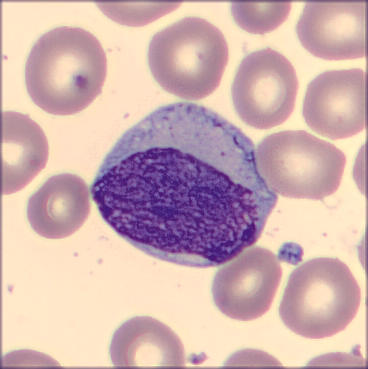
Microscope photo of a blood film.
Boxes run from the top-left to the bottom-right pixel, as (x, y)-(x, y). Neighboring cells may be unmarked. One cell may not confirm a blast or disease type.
(88, 101)-(275, 271): monoblast